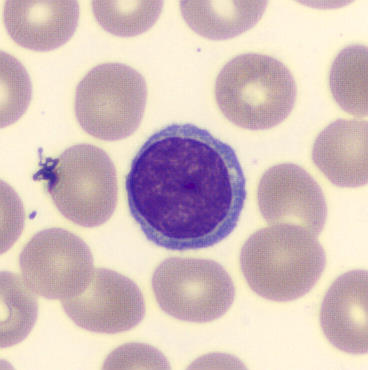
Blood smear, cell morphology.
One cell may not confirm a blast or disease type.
Cell type: lymphocyte.